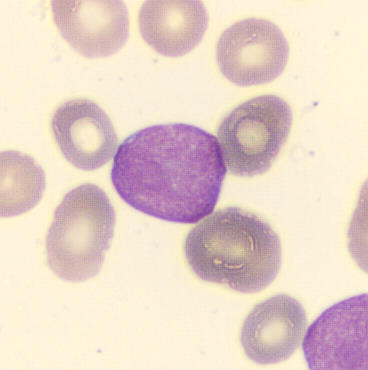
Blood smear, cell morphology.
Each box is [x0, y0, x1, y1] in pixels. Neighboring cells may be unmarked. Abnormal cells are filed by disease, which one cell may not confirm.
[111, 119, 226, 225]: lymphoblast